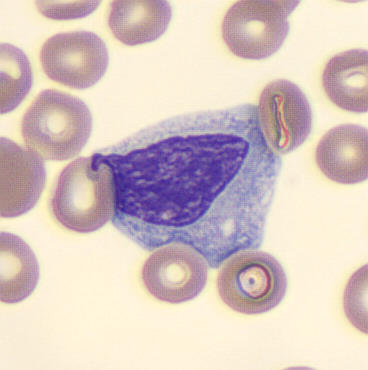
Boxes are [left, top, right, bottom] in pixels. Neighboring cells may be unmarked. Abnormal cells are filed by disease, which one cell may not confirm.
Microscope photo of a blood film.
Hyperbasophilic/activated lymphocyte: [91, 99, 286, 270]